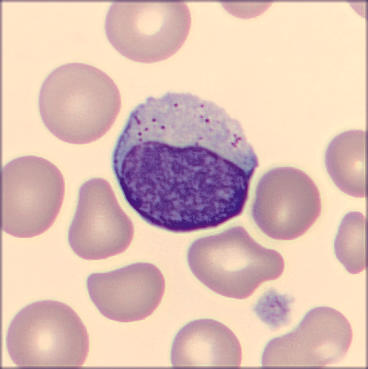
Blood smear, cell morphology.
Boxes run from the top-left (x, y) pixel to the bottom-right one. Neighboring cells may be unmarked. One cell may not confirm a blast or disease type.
Large granular lymphocyte: (109, 88) to (258, 235)